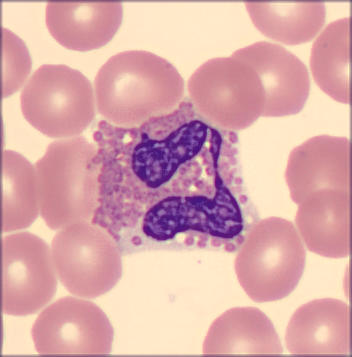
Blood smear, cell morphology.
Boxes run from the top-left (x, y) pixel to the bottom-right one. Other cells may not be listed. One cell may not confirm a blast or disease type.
Eosinophil: (90, 99) to (254, 256)